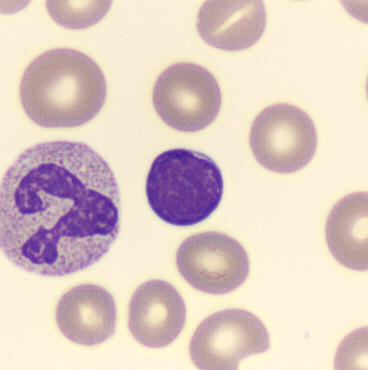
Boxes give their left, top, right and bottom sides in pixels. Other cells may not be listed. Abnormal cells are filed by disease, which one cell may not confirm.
Stained blood film.
left=2, top=140, right=128, bottom=278: neutrophil
left=142, top=145, right=227, bottom=227: follicular lymphoma cell